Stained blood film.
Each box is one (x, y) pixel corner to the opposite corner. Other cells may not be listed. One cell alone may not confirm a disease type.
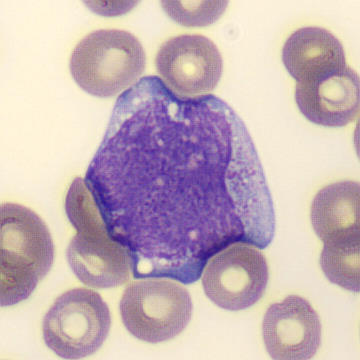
Acute promyelocytic leukemia (AML-M3) cell: (79, 68) to (280, 282)